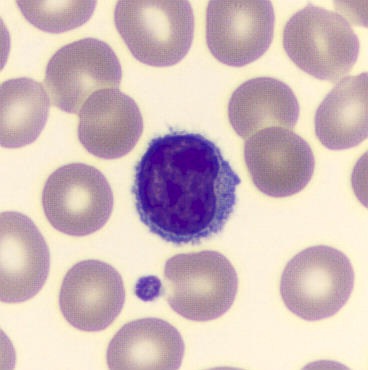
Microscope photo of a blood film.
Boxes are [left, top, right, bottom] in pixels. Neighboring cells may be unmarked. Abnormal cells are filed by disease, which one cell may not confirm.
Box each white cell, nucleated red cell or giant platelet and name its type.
Lymphocyte: [130, 126, 241, 247]